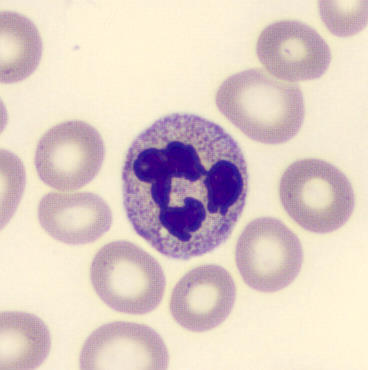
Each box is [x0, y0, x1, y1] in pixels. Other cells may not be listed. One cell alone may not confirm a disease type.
Blood smear, cell morphology.
Neutrophil: [118, 107, 253, 260]